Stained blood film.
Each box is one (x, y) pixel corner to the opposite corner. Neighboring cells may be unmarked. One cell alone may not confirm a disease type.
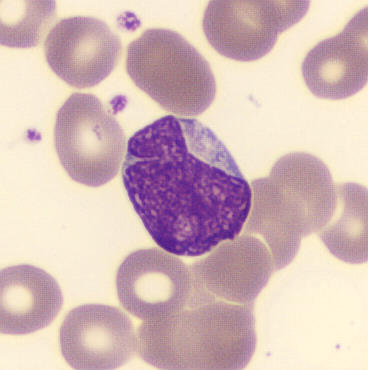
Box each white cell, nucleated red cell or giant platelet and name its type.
Undifferentiated blast or myeloblast (labeled differently on repeated readings): (120, 113) to (253, 259)